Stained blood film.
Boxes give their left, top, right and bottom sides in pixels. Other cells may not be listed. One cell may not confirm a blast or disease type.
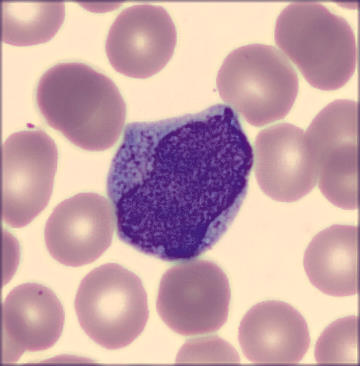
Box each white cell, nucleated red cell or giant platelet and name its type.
Acute promyelocytic leukemia (AML-M3) cell: left=103, top=107, right=253, bottom=262